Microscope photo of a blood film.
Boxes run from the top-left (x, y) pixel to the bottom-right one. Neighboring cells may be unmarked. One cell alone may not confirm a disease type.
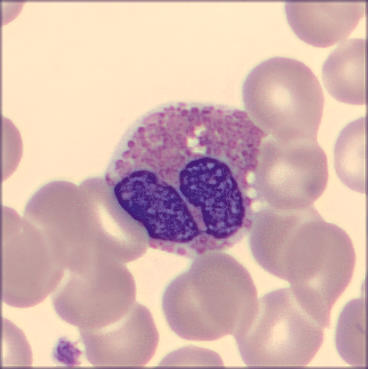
(102, 99) to (262, 258): eosinophil